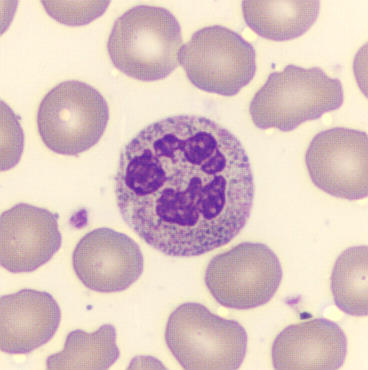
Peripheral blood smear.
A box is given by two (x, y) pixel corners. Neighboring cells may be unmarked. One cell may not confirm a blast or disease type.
Neutrophil: (113, 111)-(258, 261)